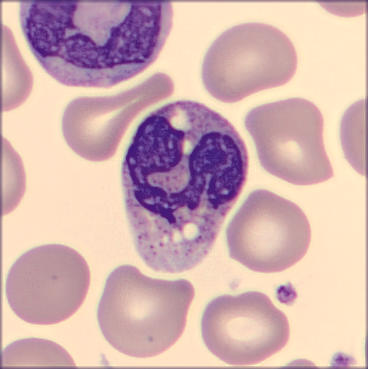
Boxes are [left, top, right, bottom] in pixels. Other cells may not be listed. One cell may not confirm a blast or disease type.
Microscope photo of a blood film.
Neutrophil: [117, 99, 250, 275]